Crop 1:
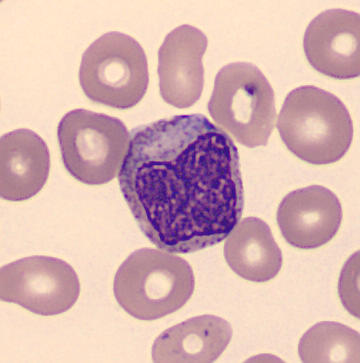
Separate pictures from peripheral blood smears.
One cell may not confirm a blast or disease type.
Myelocyte.
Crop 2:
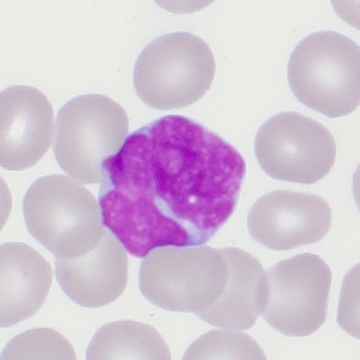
Follicular lymphoma cell.
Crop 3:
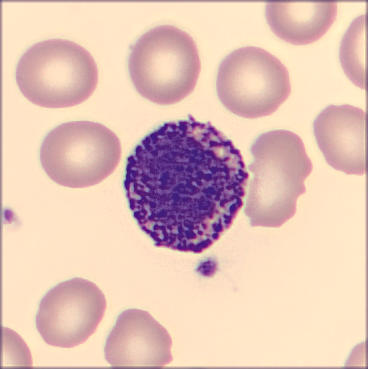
Basophil.
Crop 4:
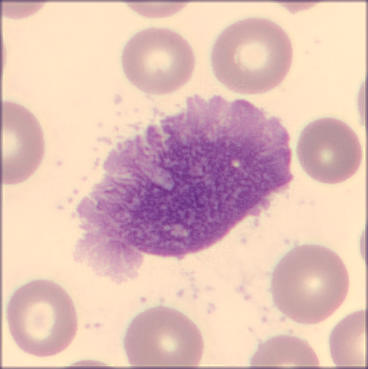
Lysed cell.